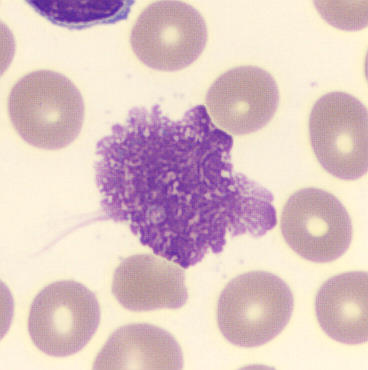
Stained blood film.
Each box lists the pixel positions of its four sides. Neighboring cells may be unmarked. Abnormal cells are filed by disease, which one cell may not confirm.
Lysed cell: left=93, top=103, right=272, bottom=269